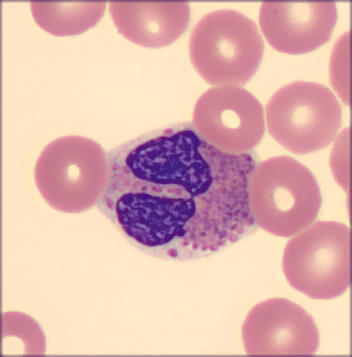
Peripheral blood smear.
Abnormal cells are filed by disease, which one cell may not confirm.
Eosinophil.